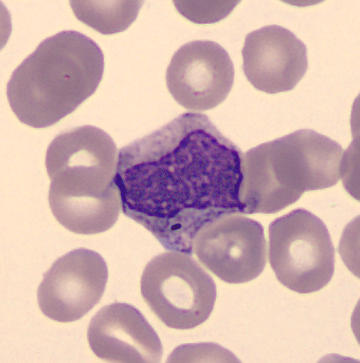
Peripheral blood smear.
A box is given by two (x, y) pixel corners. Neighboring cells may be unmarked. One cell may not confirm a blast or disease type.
Metamyelocyte: (114, 112)-(248, 255)